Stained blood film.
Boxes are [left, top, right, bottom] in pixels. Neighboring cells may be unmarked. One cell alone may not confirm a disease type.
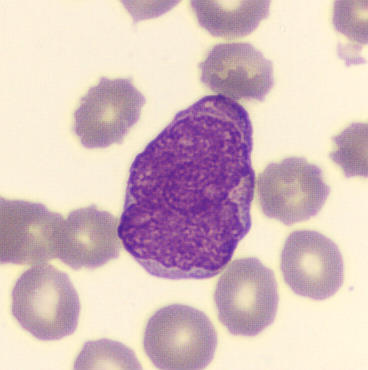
Acute promyelocytic leukemia (AML-M3) cell: [115, 93, 260, 281]